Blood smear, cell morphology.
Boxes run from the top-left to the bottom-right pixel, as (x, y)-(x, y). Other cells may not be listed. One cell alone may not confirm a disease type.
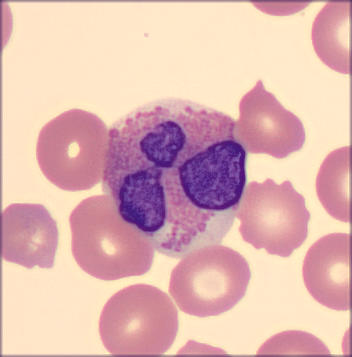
Eosinophil: (101, 96)-(248, 258)